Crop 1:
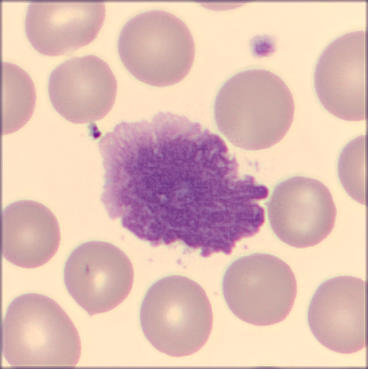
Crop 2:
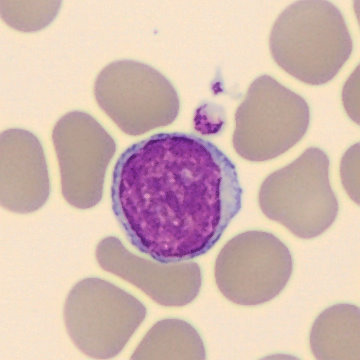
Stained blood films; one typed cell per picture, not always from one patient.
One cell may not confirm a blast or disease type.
Crop 1: lysed cell
Crop 2: chronic lymphocytic leukemia cell